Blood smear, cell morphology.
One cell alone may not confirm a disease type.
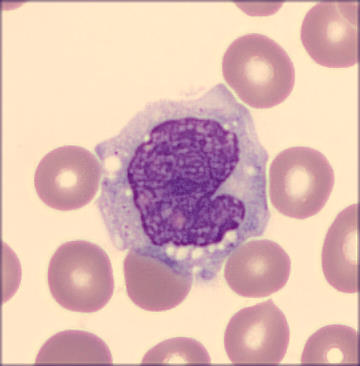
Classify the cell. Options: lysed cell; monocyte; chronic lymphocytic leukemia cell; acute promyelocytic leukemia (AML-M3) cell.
Monocyte.